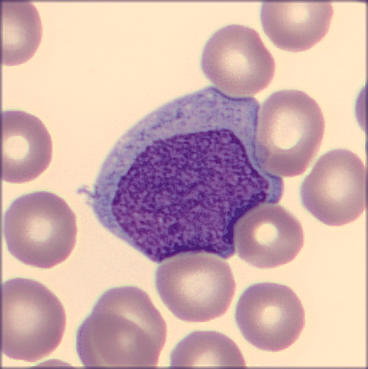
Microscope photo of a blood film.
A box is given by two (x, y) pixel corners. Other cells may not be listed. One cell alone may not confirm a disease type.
Monoblast: (89, 85)-(283, 266)